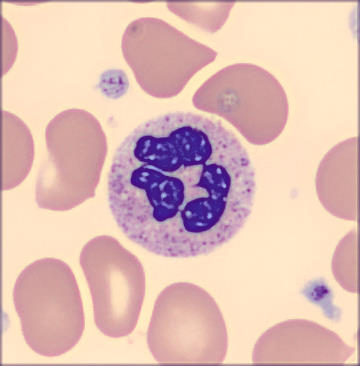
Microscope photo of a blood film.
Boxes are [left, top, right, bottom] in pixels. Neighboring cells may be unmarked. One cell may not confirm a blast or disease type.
[105, 109, 256, 260]: neutrophil